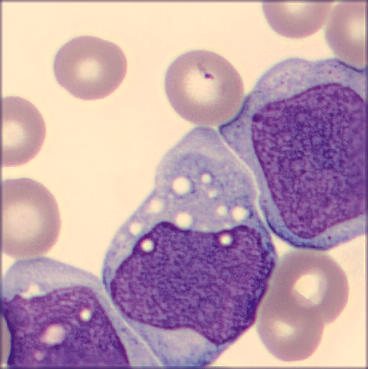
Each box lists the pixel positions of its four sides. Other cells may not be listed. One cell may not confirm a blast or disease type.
Microscope photo of a blood film.
3 cells are marked: monoblast (3).
left=6, top=239, right=103, bottom=369: monoblast
left=117, top=123, right=267, bottom=369: monoblast
left=231, top=53, right=366, bottom=253: monoblast